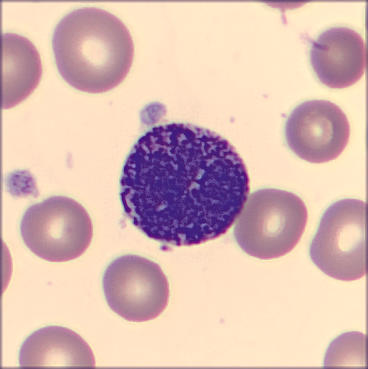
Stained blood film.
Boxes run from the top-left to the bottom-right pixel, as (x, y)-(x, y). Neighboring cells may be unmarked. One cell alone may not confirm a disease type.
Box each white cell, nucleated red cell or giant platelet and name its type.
Basophil: (118, 114)-(250, 251)